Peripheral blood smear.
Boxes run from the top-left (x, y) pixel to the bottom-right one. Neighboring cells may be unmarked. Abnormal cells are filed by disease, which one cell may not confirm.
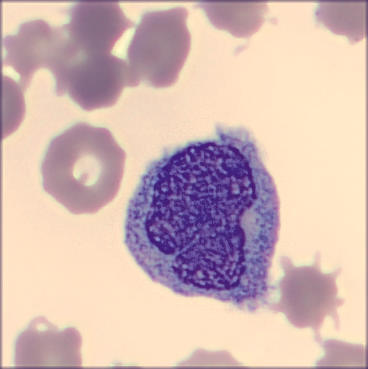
(123, 125) to (281, 314): monocyte